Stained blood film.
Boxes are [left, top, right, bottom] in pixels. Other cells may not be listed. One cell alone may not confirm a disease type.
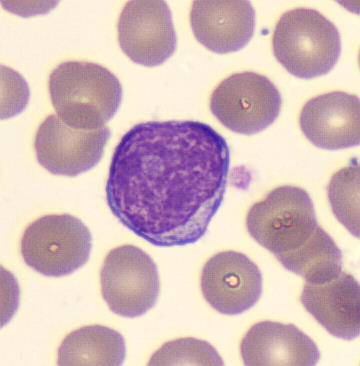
Mantle cell lymphoma cell: [102, 115, 232, 249]